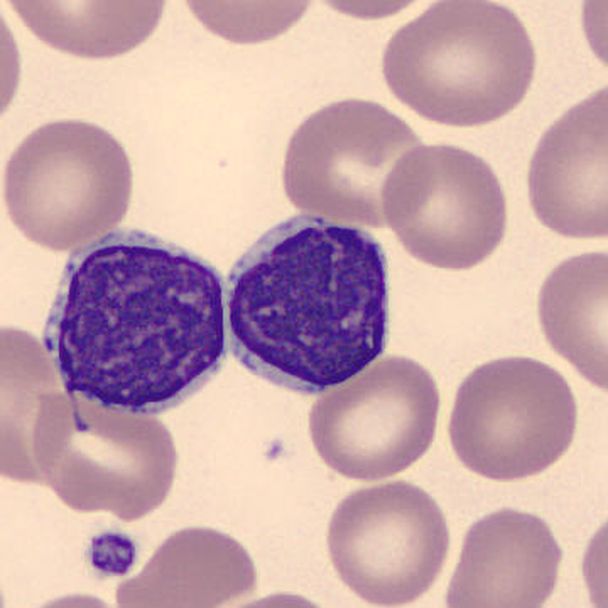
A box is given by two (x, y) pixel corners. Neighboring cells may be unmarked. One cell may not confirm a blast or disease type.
Blood smear, cell morphology.
Chronic lymphocytic leukemia cell: (44, 222)-(224, 421)
Chronic lymphocytic leukemia cell: (224, 209)-(392, 395)